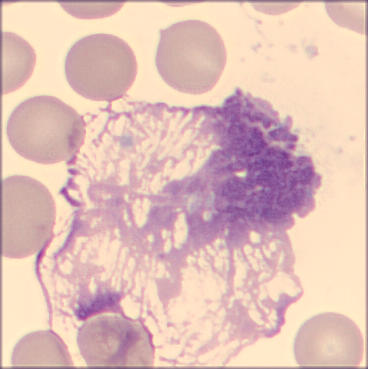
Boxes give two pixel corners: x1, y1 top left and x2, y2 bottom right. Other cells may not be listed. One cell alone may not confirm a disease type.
Peripheral blood smear.
Lysed cell: x1=37 y1=84 x2=320 y2=364